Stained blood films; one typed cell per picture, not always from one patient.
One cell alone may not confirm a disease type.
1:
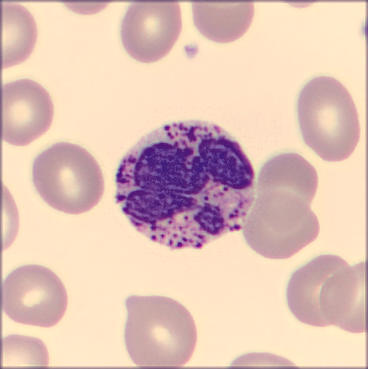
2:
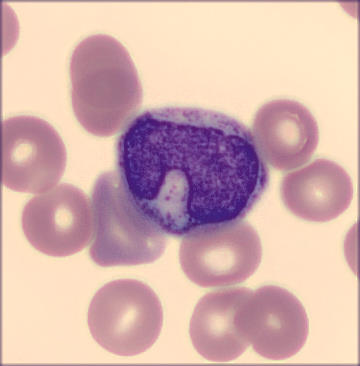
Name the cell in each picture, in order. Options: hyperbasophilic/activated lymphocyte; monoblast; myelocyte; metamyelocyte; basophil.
1: basophil
2: metamyelocyte